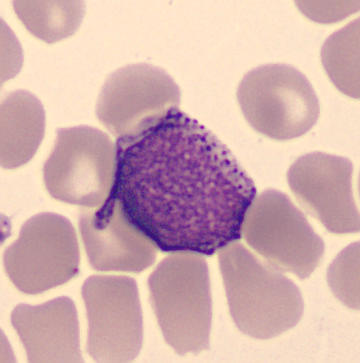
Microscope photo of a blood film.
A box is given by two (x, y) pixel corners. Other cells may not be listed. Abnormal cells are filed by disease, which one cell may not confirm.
Myelocyte: (108, 106)-(255, 255)